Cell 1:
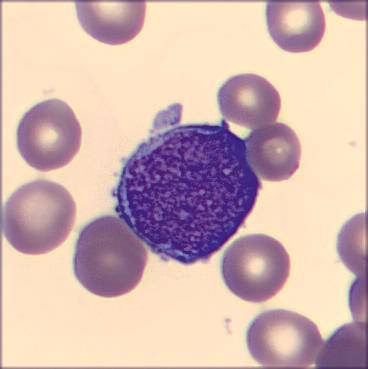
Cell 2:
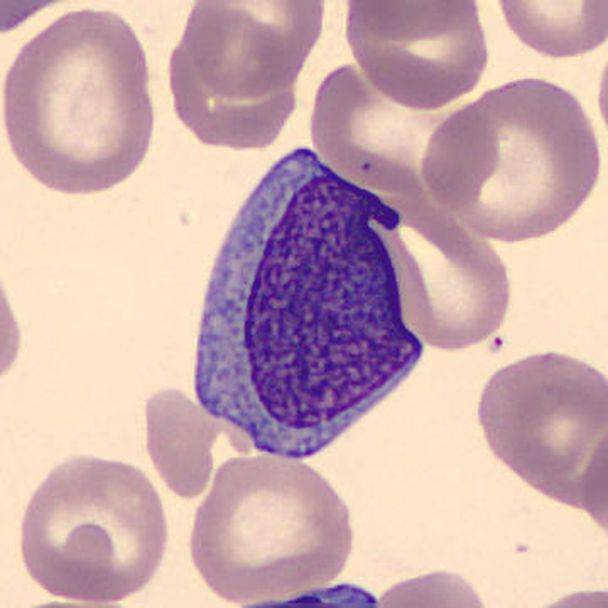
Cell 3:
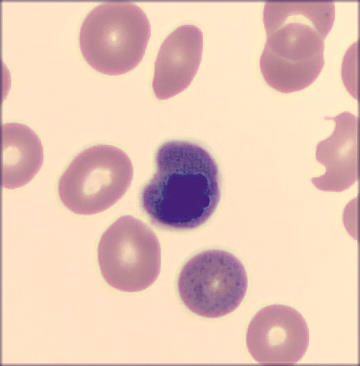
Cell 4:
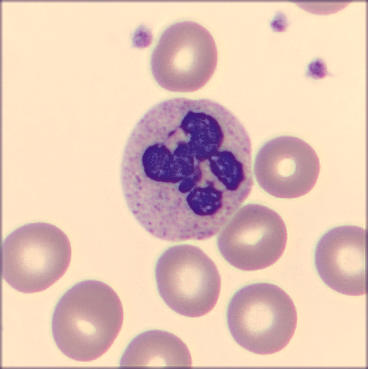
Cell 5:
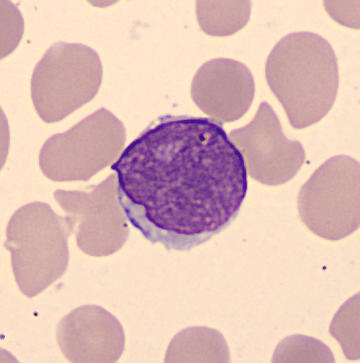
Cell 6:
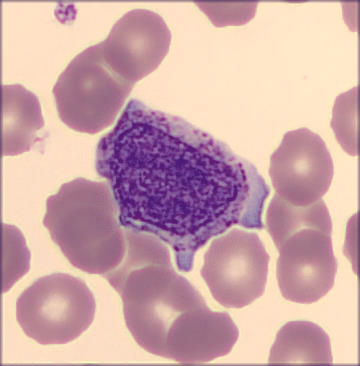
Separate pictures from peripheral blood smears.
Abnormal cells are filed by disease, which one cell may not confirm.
Cell 1: lymphoblast
Cell 2: myeloblast
Cell 3: erythroblast
Cell 4: neutrophil
Cell 5: mantle cell lymphoma cell
Cell 6: myelocyte